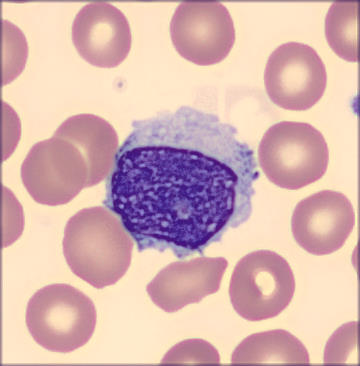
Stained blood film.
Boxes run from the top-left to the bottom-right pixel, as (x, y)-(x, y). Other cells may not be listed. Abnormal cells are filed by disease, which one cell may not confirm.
Marginal zone lymphoma cell: (103, 103)-(256, 259)